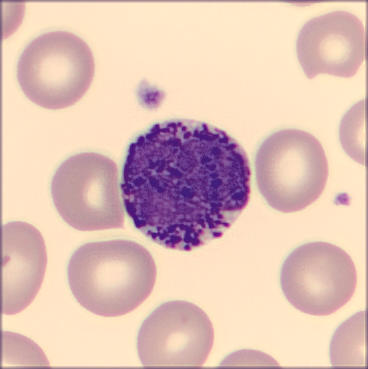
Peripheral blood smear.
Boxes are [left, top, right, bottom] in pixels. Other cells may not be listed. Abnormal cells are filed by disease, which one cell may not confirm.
[119, 116, 252, 251]: basophil